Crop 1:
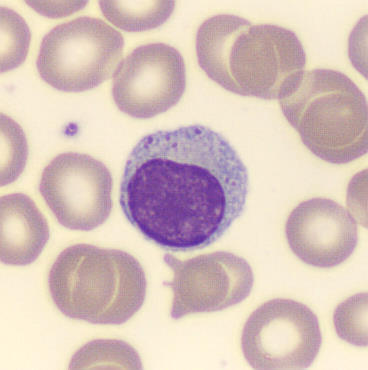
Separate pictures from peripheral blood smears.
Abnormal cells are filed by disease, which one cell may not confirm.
Large granular lymphocyte.
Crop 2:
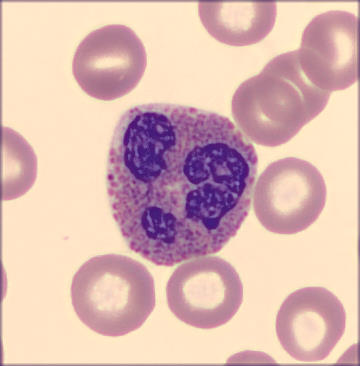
Eosinophil.
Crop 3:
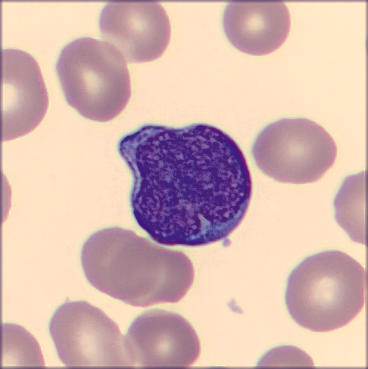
Monoblast.
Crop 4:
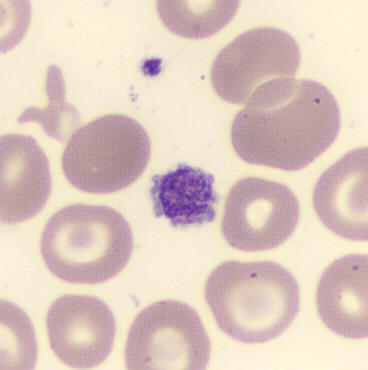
Giant platelet.